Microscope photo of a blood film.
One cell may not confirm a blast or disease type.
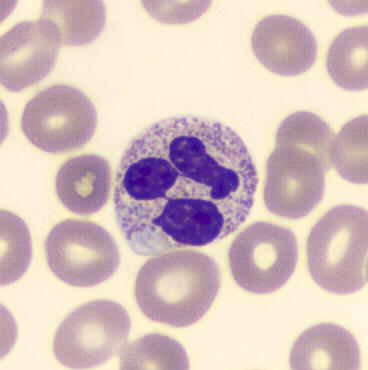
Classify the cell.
Neutrophil.